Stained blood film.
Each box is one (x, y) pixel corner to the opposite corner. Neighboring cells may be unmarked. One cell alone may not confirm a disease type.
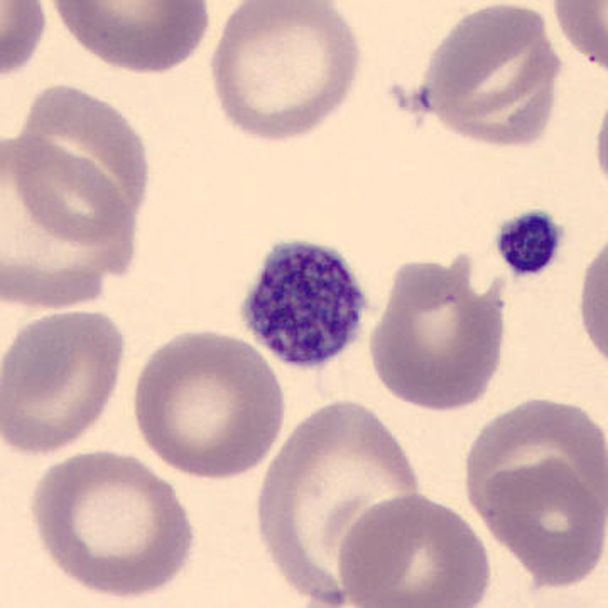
Giant platelet: (210, 222) to (414, 326)